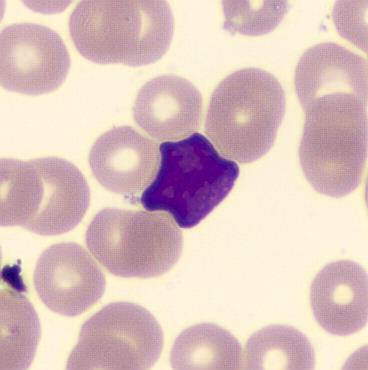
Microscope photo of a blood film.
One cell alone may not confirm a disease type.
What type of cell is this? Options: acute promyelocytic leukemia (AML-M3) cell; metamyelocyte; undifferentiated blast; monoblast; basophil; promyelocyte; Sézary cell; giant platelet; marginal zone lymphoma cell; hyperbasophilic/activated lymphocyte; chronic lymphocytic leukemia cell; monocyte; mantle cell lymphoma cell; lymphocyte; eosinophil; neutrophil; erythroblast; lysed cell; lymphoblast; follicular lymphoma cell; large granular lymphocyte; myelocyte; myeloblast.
Follicular lymphoma cell.